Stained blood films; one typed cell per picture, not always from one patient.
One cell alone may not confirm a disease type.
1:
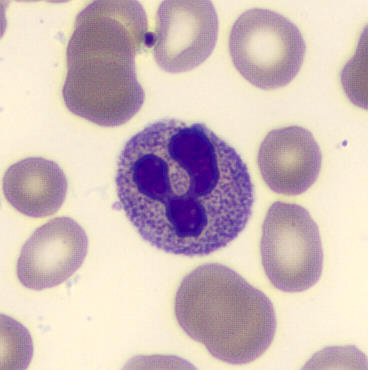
Neutrophil.
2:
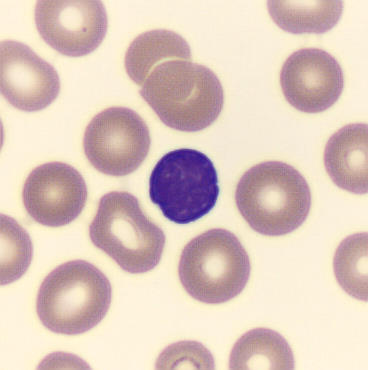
Follicular lymphoma cell.
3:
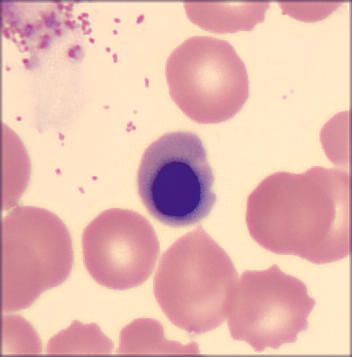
Erythroblast.